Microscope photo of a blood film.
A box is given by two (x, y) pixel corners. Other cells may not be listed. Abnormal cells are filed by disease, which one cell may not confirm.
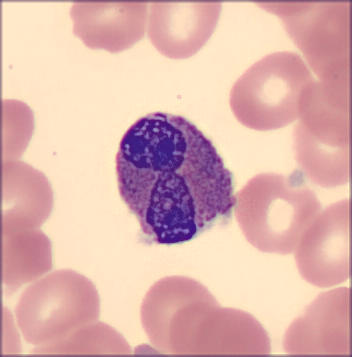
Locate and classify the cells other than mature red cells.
Eosinophil: (113, 109)-(235, 246)